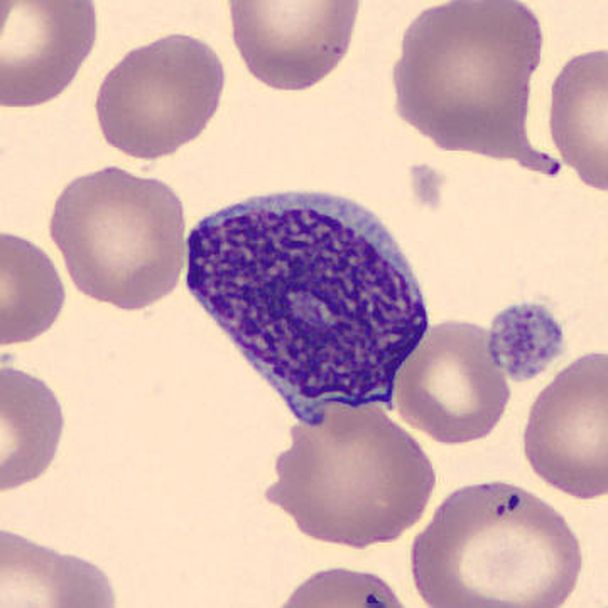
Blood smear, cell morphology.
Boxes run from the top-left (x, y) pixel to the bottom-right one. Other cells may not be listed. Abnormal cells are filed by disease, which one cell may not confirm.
Myeloblast: (183, 189) to (429, 429)